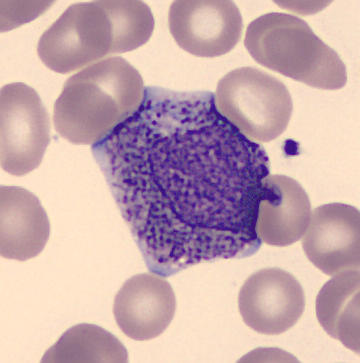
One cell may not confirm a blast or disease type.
Stained blood film.
The cell is a promyelocyte.